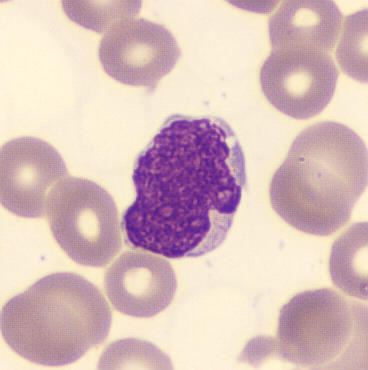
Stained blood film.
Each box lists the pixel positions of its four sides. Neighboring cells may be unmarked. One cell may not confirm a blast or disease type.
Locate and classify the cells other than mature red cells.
Myeloblast: left=121, top=112, right=249, bottom=261